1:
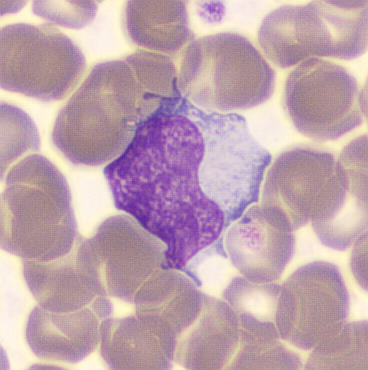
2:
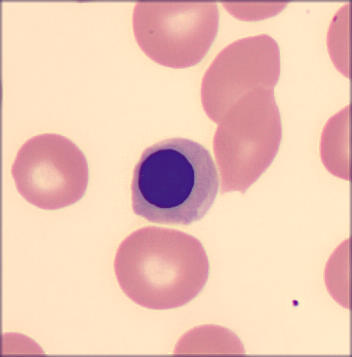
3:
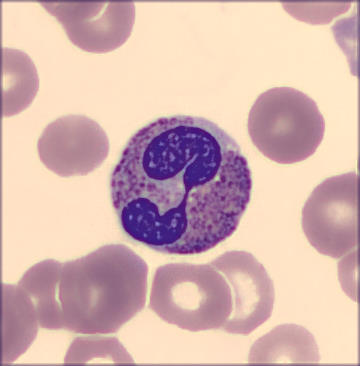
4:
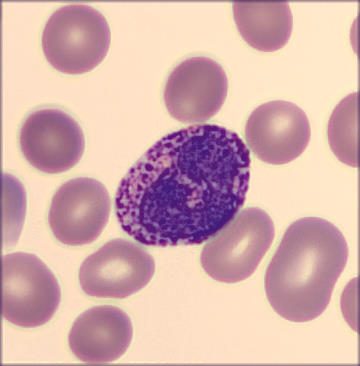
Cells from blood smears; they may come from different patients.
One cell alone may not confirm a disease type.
1: hyperbasophilic/activated lymphocyte
2: erythroblast
3: eosinophil
4: basophil